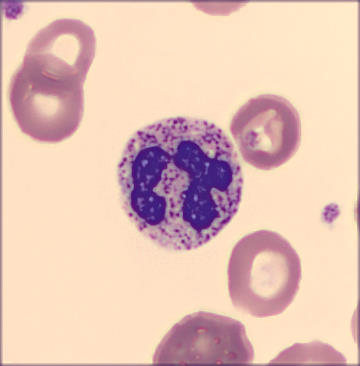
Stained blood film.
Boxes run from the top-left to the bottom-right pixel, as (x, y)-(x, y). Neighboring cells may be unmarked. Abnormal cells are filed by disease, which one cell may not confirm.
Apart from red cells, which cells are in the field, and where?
Neutrophil: (116, 115)-(245, 254)